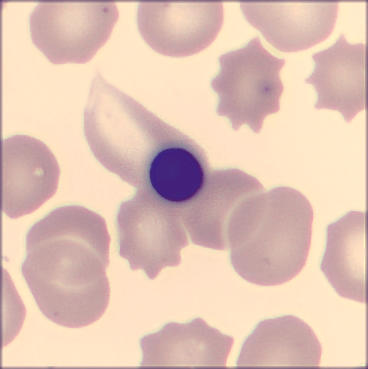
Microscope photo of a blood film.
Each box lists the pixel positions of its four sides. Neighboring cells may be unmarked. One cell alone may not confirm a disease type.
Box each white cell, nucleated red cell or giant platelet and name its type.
Erythroblast: left=144, top=133, right=207, bottom=202